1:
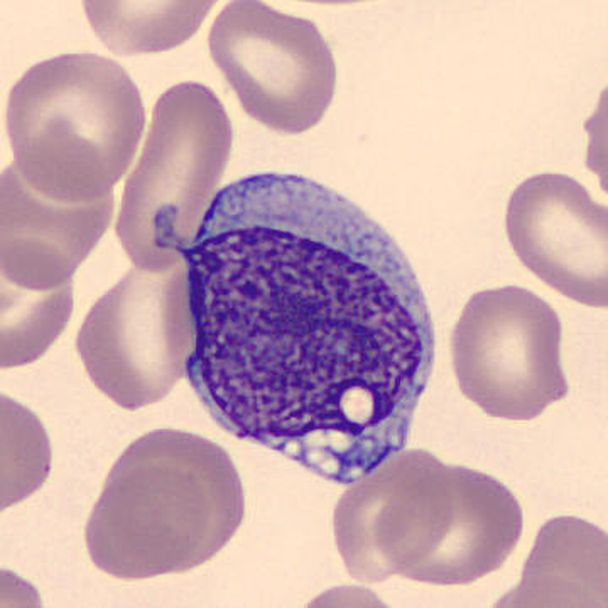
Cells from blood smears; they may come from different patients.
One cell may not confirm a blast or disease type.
Monoblast.
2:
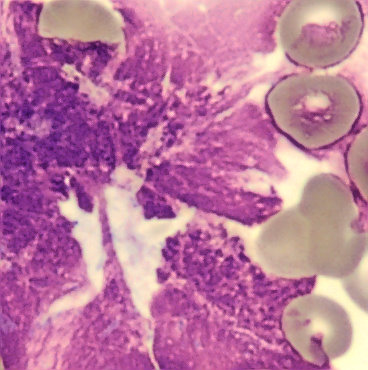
Lysed cell.